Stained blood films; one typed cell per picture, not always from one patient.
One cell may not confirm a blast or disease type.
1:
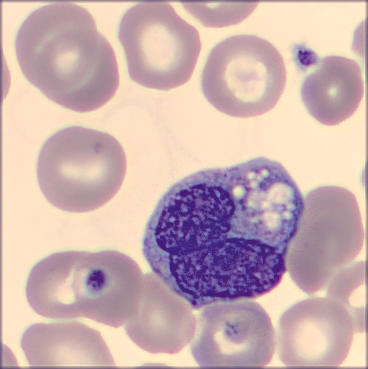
Monocyte.
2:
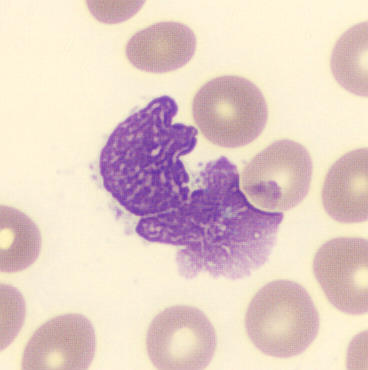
Lysed cell.